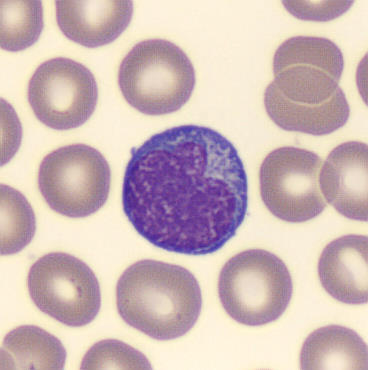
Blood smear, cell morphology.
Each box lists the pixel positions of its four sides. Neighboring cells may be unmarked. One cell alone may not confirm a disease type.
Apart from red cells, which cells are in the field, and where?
Hyperbasophilic/activated lymphocyte: left=118, top=120, right=253, bottom=259